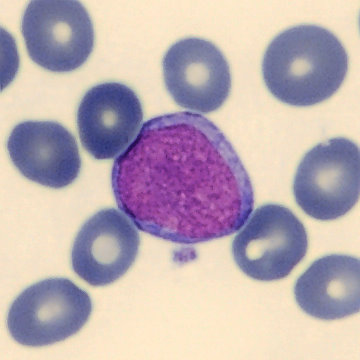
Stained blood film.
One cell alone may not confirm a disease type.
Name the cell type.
The cell is an undifferentiated blast.